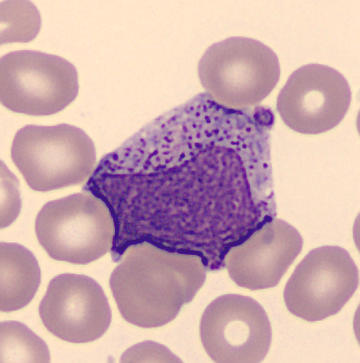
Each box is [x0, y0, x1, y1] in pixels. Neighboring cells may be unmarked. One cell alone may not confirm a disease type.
Stained blood film.
Promyelocyte: [84, 92, 270, 275]